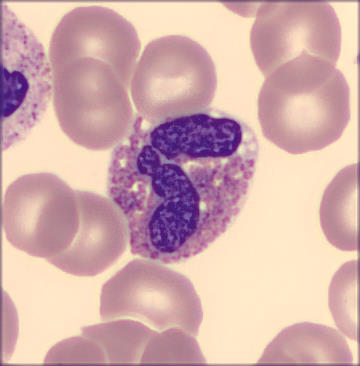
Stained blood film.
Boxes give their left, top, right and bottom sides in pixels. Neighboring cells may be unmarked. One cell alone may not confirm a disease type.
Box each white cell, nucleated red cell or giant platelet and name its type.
Eosinophil: left=0, top=6, right=50, bottom=156
Eosinophil: left=106, top=106, right=259, bottom=265